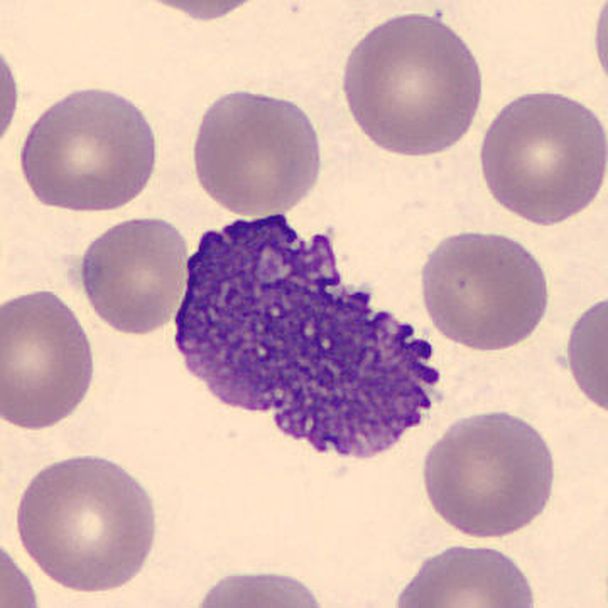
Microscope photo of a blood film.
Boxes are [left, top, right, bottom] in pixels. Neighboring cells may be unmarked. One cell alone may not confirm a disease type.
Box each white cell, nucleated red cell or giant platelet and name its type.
Lysed cell: [169, 207, 437, 461]